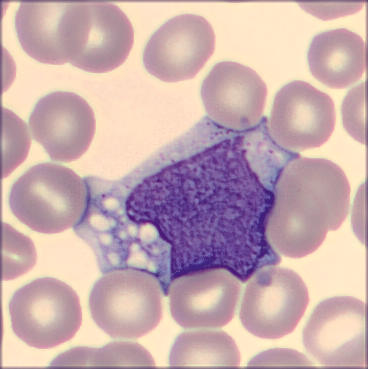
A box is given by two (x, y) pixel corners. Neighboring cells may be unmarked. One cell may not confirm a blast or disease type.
Blood smear, cell morphology.
(83, 115)-(288, 295): monocyte